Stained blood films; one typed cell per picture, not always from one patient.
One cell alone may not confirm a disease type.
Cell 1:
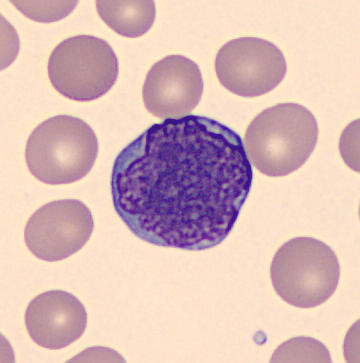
Lymphoblast.
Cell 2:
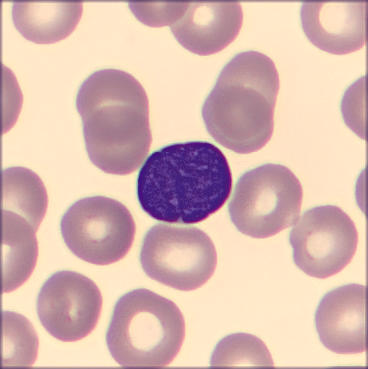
Follicular lymphoma cell.